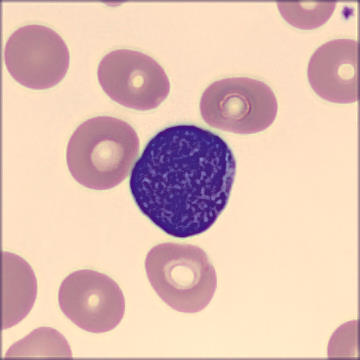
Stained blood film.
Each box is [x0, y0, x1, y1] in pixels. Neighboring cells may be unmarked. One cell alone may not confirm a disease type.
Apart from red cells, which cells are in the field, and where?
Lymphoblast: [128, 121, 238, 239]